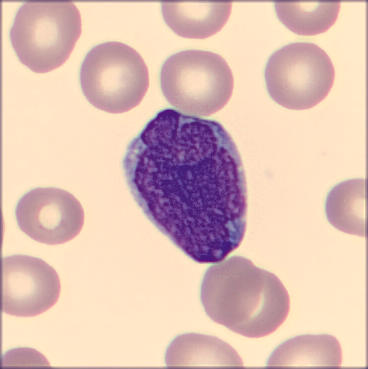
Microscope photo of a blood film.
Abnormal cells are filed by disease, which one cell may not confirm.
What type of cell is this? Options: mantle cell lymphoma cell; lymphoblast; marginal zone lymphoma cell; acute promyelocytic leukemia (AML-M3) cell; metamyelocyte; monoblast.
Lymphoblast.